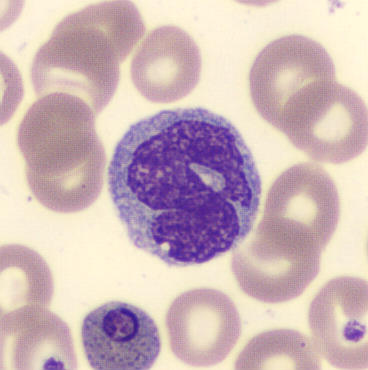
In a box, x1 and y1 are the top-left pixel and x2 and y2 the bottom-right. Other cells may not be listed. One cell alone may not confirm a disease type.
Blood smear, cell morphology.
Monocyte: x1=106 y1=106 x2=262 y2=268